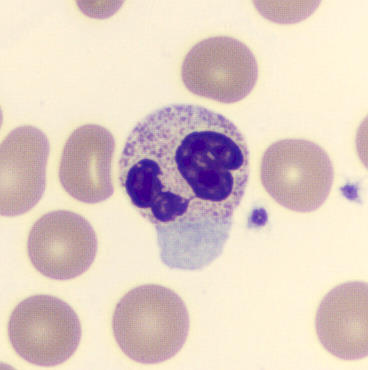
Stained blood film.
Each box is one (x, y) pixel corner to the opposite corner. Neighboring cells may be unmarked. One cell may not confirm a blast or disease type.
Neutrophil: (115, 101) to (254, 272)